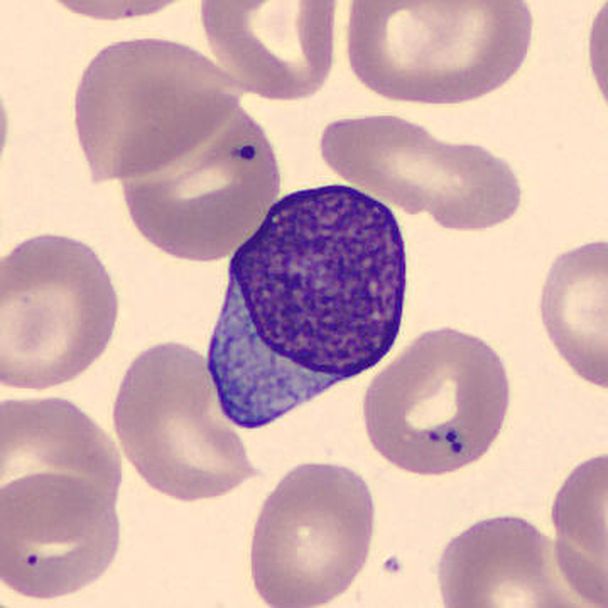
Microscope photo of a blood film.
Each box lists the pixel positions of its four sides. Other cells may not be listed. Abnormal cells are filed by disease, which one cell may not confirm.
Myeloblast: left=207, top=182, right=412, bottom=427